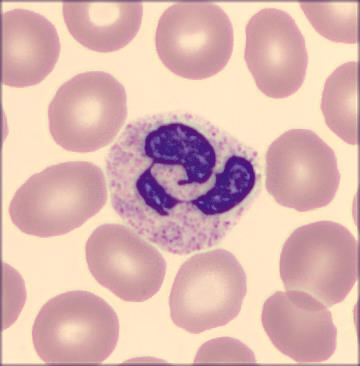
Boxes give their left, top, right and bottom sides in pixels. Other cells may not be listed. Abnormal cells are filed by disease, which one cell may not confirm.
Blood smear, cell morphology.
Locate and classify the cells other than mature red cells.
Neutrophil: left=105, top=106, right=258, bottom=256